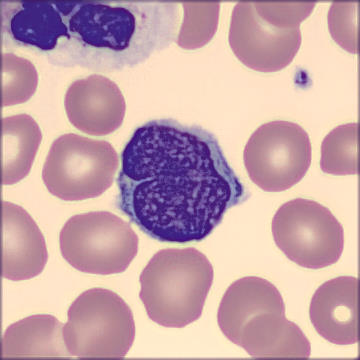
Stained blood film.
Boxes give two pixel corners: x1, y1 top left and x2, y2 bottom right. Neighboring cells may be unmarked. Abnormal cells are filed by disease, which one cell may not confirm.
x1=116 y1=116 x2=242 y2=244: chronic lymphocytic leukemia cell